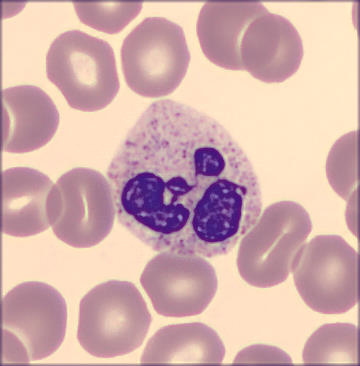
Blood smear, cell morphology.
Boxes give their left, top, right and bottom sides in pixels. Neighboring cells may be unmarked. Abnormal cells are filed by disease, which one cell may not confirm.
Neutrophil: left=106, top=99, right=262, bottom=258